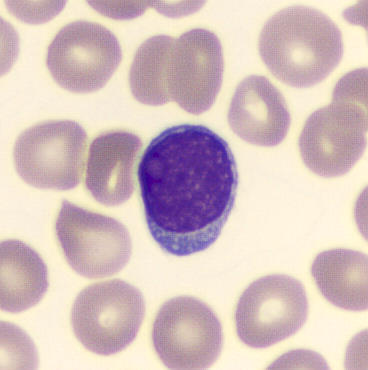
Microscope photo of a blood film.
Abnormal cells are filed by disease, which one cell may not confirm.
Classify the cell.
Marginal zone lymphoma cell.